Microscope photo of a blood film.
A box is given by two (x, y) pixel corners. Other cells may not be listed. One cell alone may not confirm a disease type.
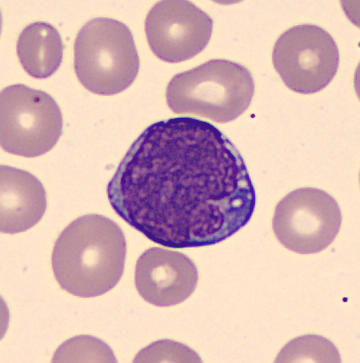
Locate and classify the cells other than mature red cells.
Lymphoblast: (105, 115)-(257, 250)